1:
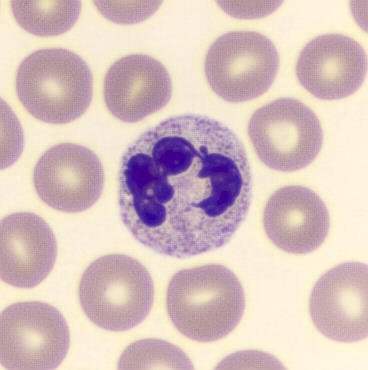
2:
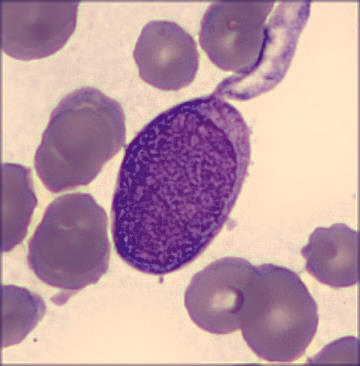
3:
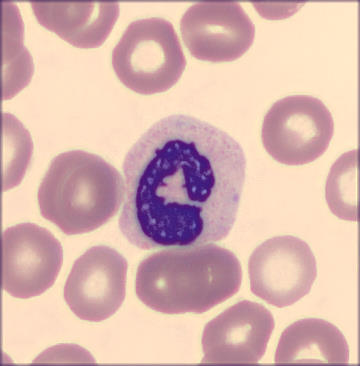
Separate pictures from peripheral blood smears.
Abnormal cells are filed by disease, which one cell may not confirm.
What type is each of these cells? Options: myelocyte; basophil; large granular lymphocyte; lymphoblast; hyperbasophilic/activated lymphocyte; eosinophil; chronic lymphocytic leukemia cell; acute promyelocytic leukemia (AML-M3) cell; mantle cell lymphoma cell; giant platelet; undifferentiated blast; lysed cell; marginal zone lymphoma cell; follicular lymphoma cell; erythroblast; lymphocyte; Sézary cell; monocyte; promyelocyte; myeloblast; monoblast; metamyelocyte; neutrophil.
1: neutrophil
2: acute promyelocytic leukemia (AML-M3) cell
3: neutrophil